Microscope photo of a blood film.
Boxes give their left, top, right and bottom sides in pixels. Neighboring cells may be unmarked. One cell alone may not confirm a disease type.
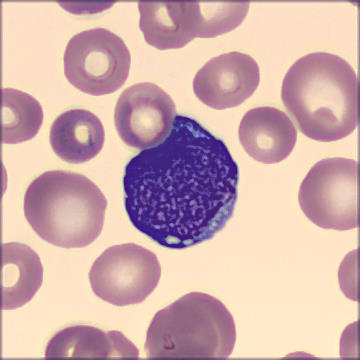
Lymphoblast: left=121, top=115, right=241, bottom=252